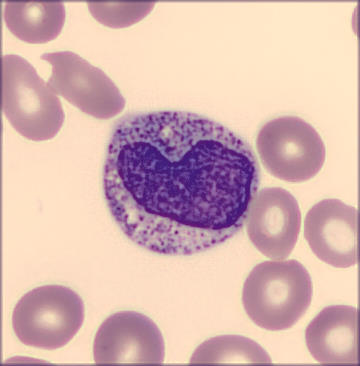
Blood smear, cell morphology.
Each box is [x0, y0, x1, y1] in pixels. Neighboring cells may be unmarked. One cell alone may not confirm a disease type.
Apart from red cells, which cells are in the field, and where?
Metamyelocyte: [100, 104, 259, 257]